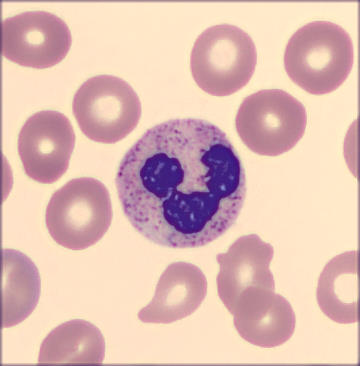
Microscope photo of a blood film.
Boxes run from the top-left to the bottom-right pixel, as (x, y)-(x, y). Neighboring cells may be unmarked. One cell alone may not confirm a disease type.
Neutrophil: (114, 117)-(248, 250)